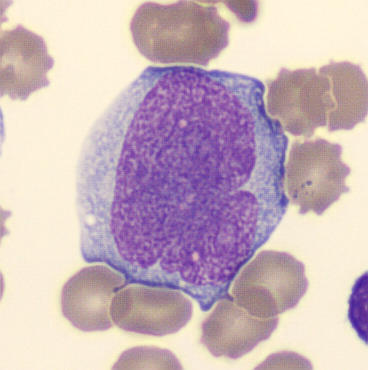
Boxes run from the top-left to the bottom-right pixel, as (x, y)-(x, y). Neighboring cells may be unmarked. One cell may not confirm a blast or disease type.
Blood smear, cell morphology.
Monoblast: (72, 54)-(292, 309)
Lymphocyte: (345, 255)-(368, 358)